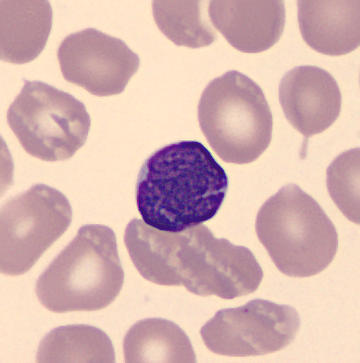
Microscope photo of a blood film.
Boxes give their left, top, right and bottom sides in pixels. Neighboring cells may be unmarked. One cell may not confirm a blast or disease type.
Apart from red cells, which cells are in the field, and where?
Follicular lymphoma cell: left=132, top=137, right=228, bottom=235